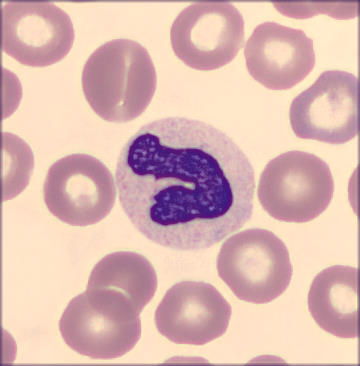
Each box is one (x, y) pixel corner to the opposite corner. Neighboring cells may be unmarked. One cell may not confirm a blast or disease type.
Blood smear, cell morphology.
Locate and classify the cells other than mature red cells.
Neutrophil: (114, 115) to (255, 253)